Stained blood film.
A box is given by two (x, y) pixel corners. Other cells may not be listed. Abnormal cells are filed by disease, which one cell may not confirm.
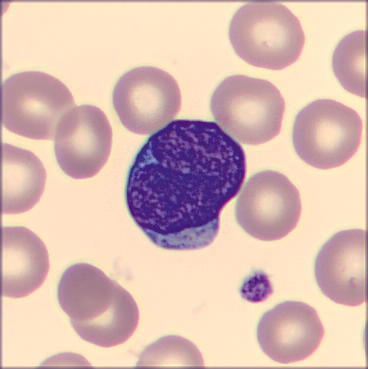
(121, 116)-(247, 250): lymphoblast